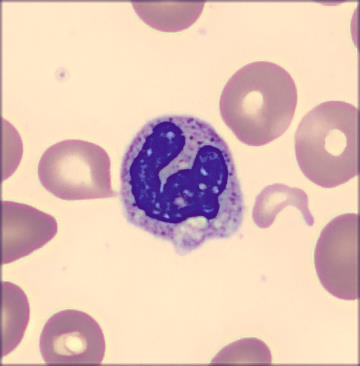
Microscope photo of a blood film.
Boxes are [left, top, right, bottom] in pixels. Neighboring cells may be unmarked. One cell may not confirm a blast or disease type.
[117, 114, 245, 256]: neutrophil